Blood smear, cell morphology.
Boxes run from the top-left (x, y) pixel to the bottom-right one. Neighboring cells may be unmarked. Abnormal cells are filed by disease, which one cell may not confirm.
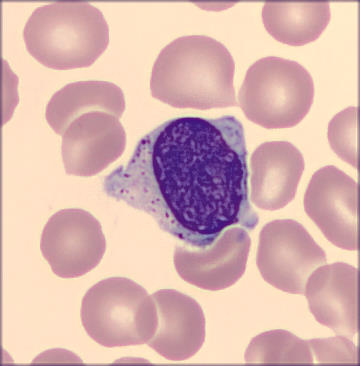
Large granular lymphocyte: (108, 113) to (255, 248)